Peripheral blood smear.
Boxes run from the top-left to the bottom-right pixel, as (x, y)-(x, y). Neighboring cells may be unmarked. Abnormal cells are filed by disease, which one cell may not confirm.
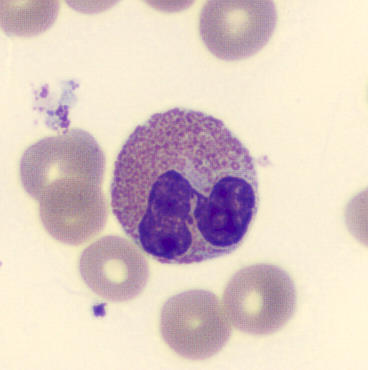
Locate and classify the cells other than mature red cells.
Eosinophil: (108, 105)-(261, 267)